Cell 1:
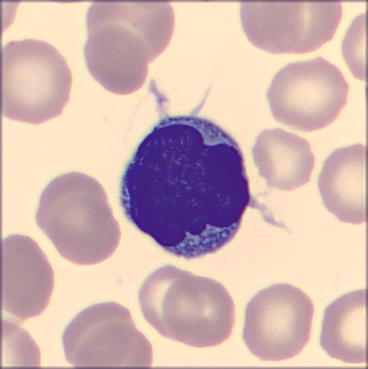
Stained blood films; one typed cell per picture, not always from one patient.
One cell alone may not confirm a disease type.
Sézary cell.
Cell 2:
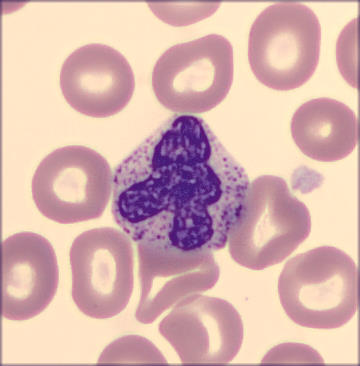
Neutrophil.
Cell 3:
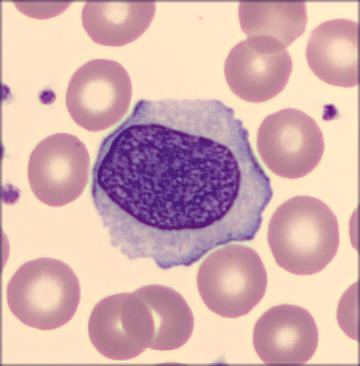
Hyperbasophilic/activated lymphocyte.
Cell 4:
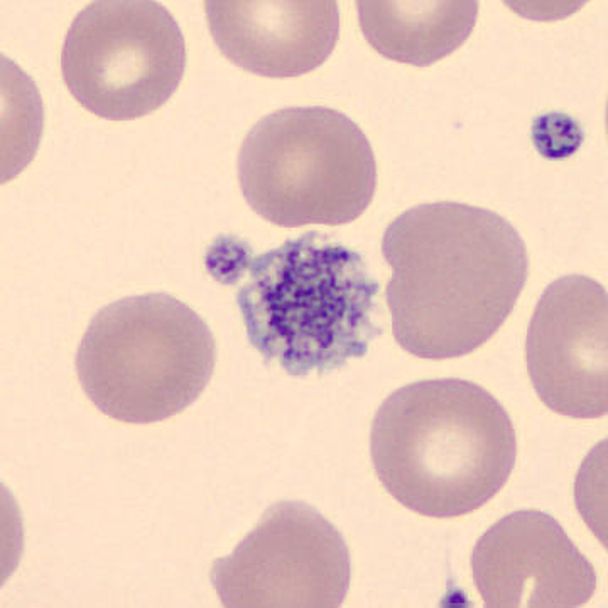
Giant platelet.
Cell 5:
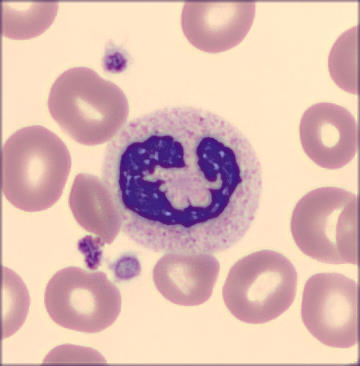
Neutrophil.
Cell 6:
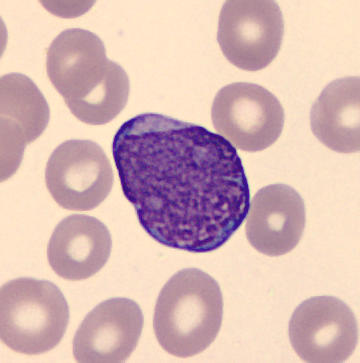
Lymphoblast.